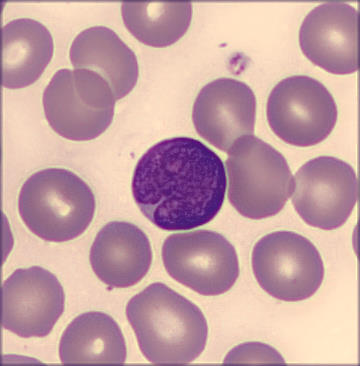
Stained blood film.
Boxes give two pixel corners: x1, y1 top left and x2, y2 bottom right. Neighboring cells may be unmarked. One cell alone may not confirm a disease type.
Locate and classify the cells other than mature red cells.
Follicular lymphoma cell: x1=129 y1=134 x2=226 y2=231